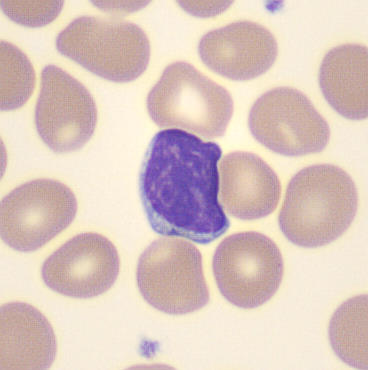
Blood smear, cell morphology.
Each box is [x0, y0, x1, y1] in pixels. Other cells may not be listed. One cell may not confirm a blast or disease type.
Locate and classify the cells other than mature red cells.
Chronic lymphocytic leukemia cell: [134, 123, 229, 246]